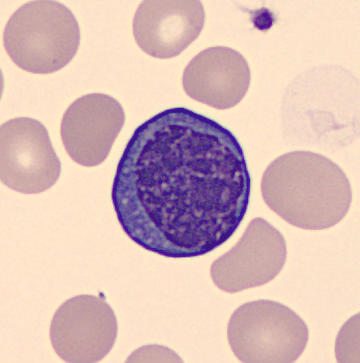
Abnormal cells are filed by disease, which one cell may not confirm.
Peripheral blood smear.
This is a hyperbasophilic/activated lymphocyte.